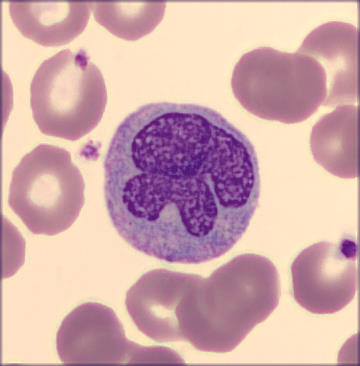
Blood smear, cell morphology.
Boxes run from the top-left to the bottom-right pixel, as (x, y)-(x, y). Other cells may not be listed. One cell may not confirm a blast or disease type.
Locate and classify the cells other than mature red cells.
Monocyte: (101, 100)-(262, 265)